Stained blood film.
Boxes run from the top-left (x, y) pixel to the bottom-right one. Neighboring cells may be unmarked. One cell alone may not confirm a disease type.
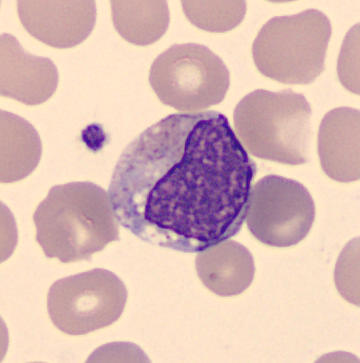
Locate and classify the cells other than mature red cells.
Metamyelocyte: (108, 106) to (255, 254)